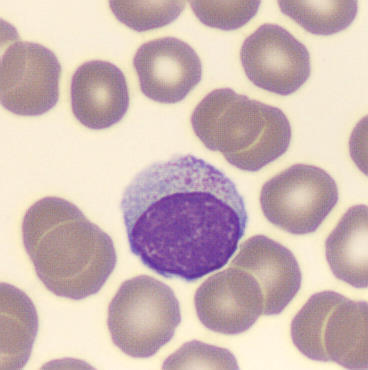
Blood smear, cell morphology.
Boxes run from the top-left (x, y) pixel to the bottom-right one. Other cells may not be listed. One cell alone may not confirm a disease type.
Large granular lymphocyte: (118, 152) to (250, 283)